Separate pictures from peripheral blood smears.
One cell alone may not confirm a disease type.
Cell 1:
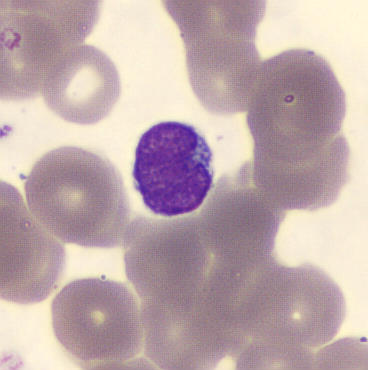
Sézary cell.
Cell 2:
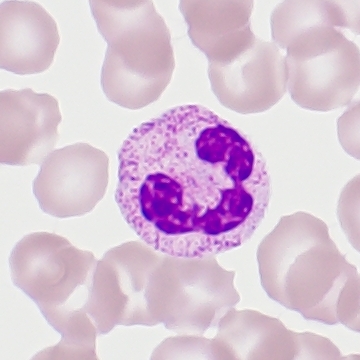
Neutrophil.